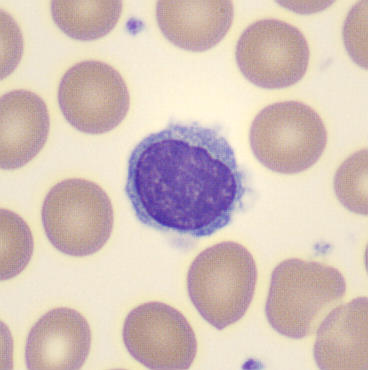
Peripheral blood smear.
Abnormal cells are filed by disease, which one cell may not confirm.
The cell is a chronic lymphocytic leukemia cell.